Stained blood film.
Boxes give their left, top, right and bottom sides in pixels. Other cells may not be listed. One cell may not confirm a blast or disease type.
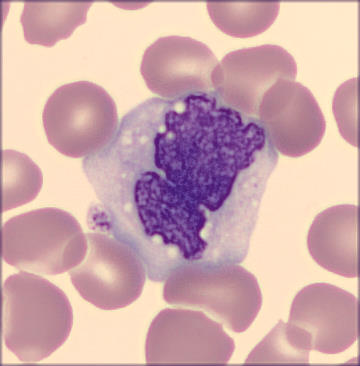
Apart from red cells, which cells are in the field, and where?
Monocyte: left=83, top=86, right=274, bottom=286